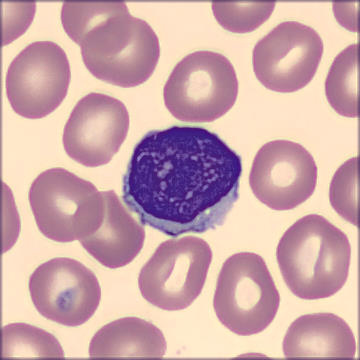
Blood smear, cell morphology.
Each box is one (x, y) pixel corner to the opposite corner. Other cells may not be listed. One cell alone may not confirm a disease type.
(123, 122) to (243, 236): chronic lymphocytic leukemia cell